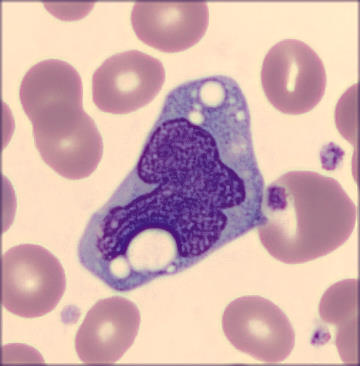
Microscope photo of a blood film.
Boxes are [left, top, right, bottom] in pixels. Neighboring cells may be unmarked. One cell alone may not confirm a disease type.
[80, 74, 264, 292]: monocyte